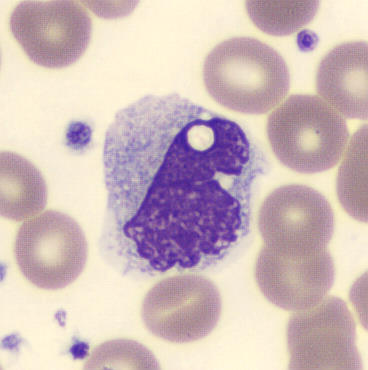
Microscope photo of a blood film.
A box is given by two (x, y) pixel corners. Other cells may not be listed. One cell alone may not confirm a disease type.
(97, 90)-(263, 282): monocyte